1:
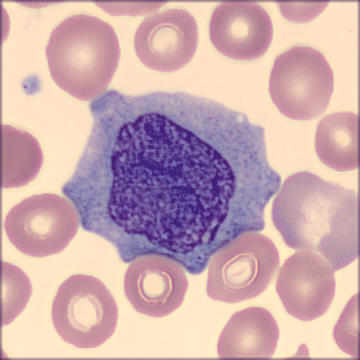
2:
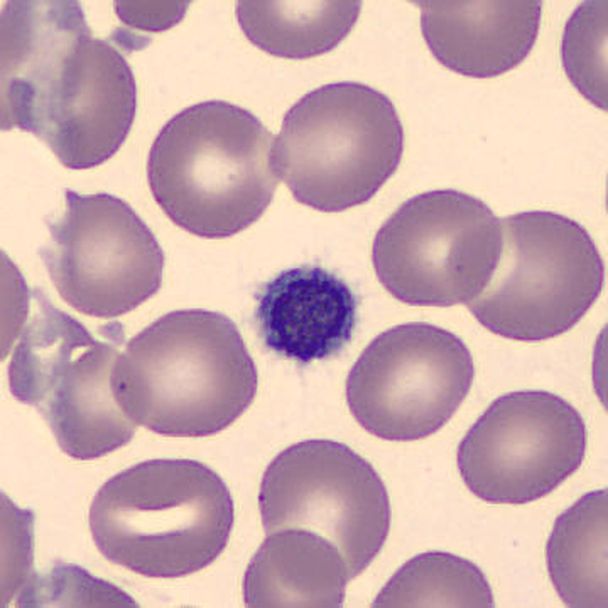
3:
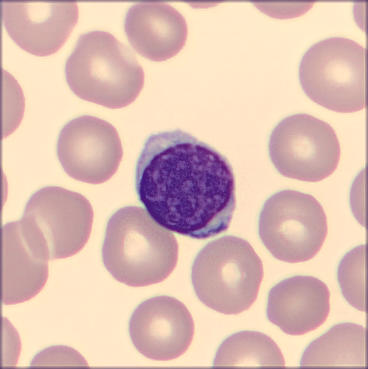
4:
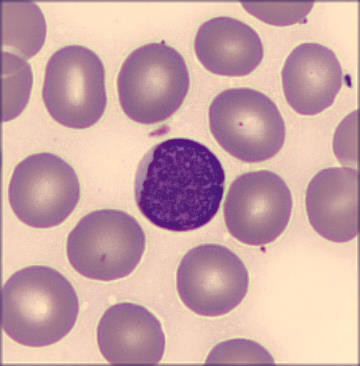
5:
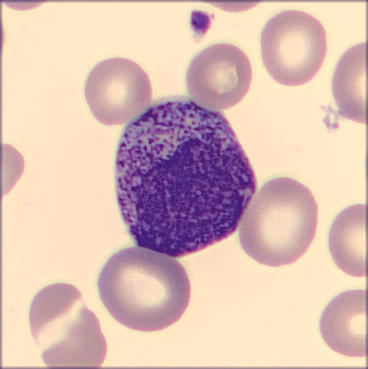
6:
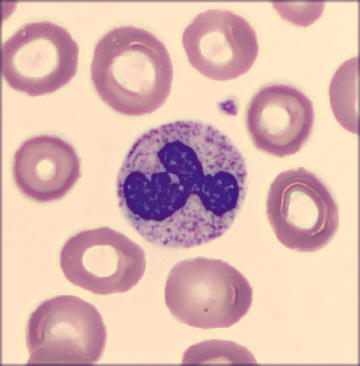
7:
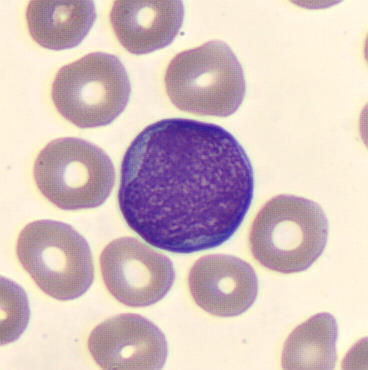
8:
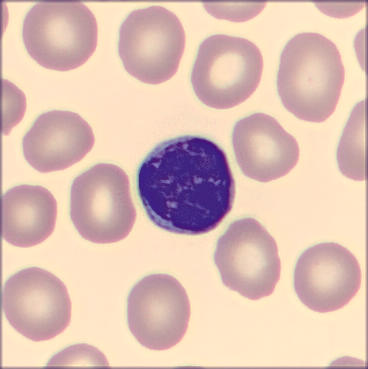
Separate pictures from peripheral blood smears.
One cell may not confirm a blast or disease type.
1: monoblast
2: giant platelet
3: chronic lymphocytic leukemia cell
4: follicular lymphoma cell
5: myelocyte
6: neutrophil
7: myeloblast
8: chronic lymphocytic leukemia cell